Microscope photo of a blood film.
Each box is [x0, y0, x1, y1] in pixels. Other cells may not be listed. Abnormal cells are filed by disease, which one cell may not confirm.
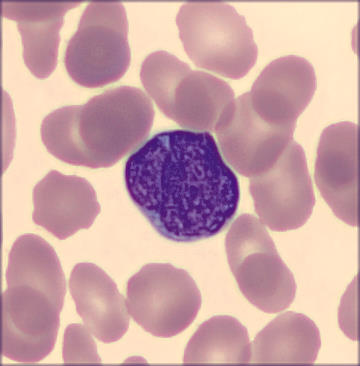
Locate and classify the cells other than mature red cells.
Lymphoblast: [123, 129, 239, 244]